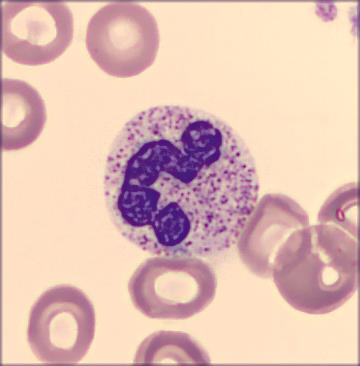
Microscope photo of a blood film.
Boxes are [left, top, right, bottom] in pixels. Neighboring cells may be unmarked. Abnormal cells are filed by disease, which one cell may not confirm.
[102, 102, 259, 258]: neutrophil